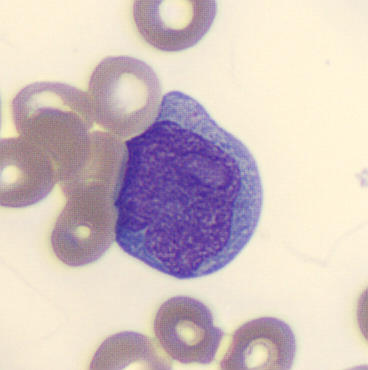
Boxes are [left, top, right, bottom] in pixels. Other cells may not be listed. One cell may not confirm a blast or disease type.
Stained blood film.
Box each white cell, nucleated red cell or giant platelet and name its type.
Myeloblast: [109, 88, 269, 283]